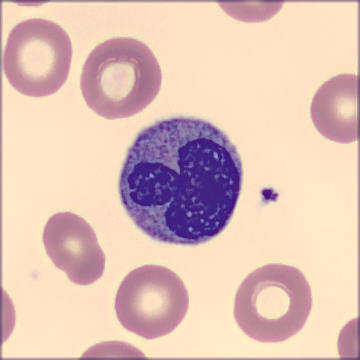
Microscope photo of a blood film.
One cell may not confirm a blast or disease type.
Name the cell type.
Monocyte.